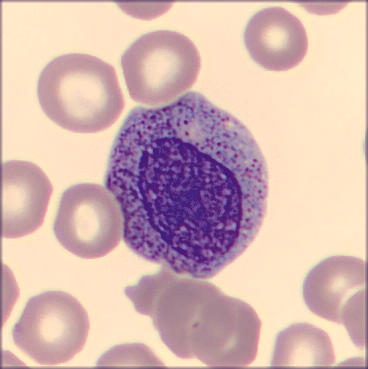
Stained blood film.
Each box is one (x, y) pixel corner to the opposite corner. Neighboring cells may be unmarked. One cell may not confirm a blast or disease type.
(101, 90) to (271, 280): myelocyte